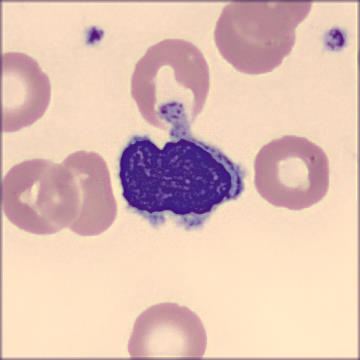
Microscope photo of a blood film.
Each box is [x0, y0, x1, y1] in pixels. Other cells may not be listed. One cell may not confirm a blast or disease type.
[118, 125, 245, 232]: large granular lymphocyte